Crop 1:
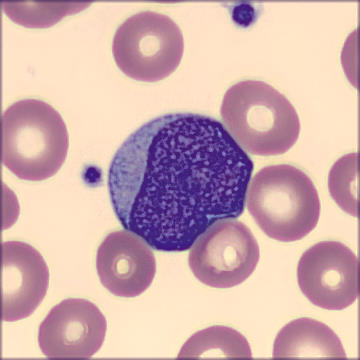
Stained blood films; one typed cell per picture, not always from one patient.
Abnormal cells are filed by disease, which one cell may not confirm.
Myeloblast.
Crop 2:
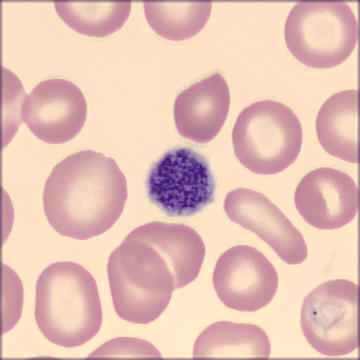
Giant platelet.
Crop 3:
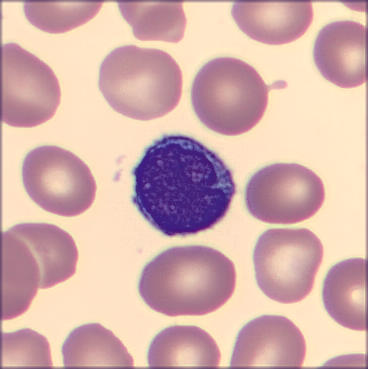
Lymphocyte.
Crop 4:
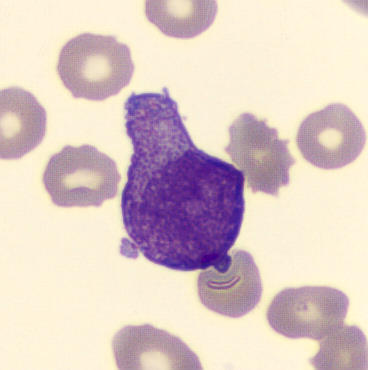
Acute promyelocytic leukemia (AML-M3) cell.
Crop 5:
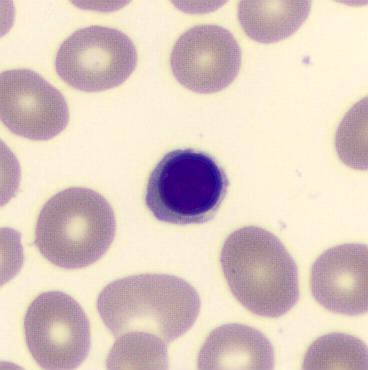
Erythroblast.
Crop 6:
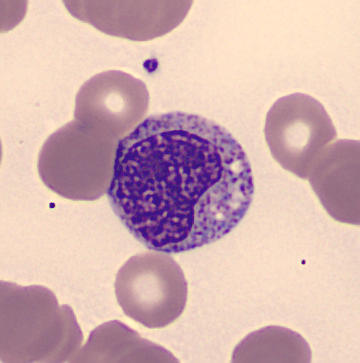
Myelocyte.